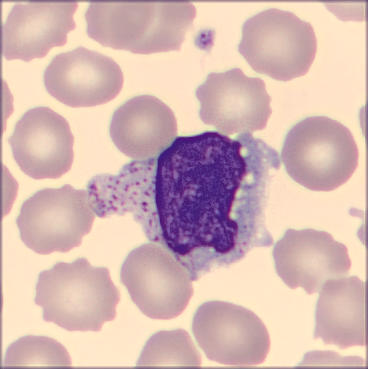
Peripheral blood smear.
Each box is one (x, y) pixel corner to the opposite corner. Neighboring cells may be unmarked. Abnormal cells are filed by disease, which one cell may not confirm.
Large granular lymphocyte: (140, 127) to (270, 280)